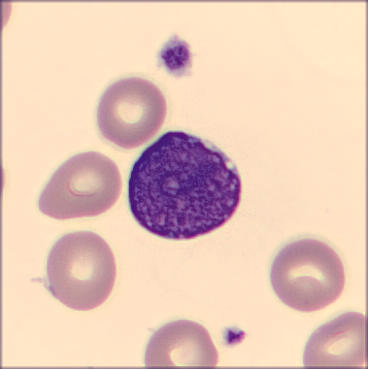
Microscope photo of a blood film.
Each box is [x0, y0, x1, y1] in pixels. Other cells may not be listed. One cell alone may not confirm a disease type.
Lymphoblast: [125, 128, 241, 240]